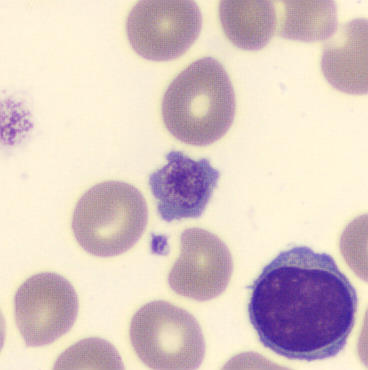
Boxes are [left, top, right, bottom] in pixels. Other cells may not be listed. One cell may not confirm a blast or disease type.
Microscope photo of a blood film.
[147, 151, 223, 221]: giant platelet
[245, 243, 357, 363]: lymphocyte